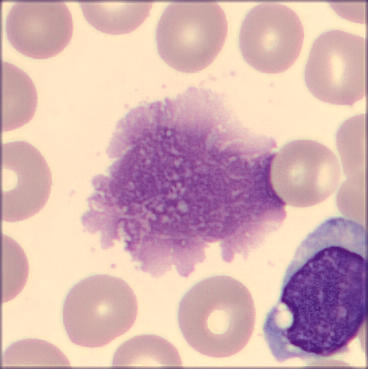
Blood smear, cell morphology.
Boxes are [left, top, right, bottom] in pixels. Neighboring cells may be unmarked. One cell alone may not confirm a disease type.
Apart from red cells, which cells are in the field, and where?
Lysed cell: [84, 93, 286, 279]
Marginal zone lymphoma cell: [255, 208, 347, 355]